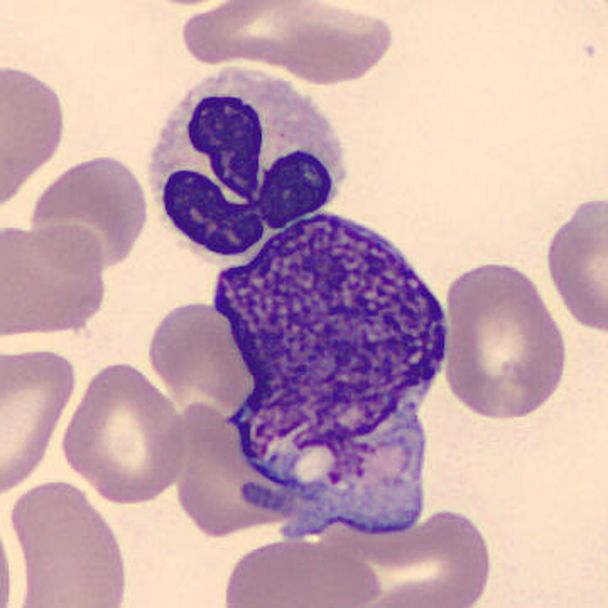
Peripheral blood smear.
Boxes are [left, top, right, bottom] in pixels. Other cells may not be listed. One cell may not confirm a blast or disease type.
Neutrophil: [125, 60, 341, 260]
Monoblast: [218, 209, 451, 515]